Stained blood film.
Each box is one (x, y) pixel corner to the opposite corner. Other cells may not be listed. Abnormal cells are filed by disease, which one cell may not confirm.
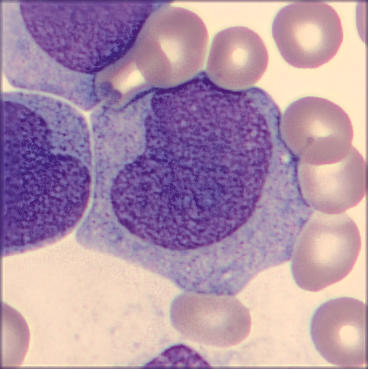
Monoblast: (3, 0) to (176, 112)
Monoblast: (84, 67) to (305, 295)